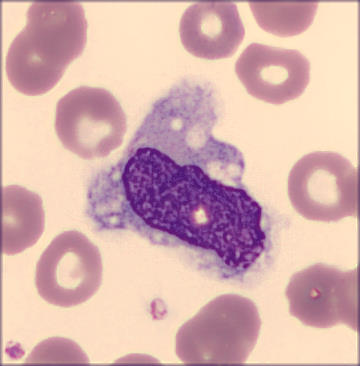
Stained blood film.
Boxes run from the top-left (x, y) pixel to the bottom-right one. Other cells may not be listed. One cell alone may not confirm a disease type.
Monocyte: (85, 73) to (269, 287)